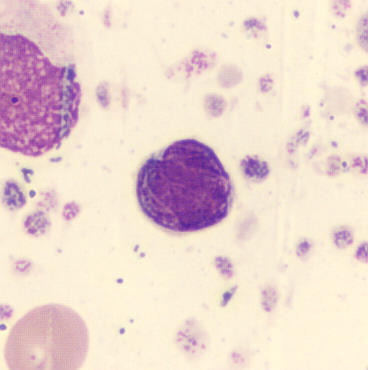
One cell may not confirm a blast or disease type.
Microscope photo of a blood film.
Classified as a Sézary cell.